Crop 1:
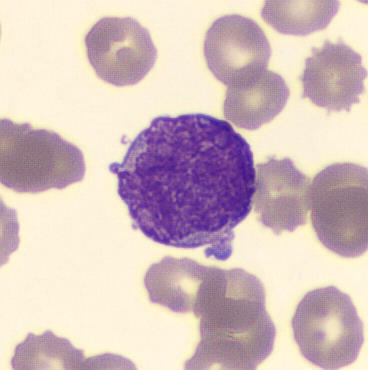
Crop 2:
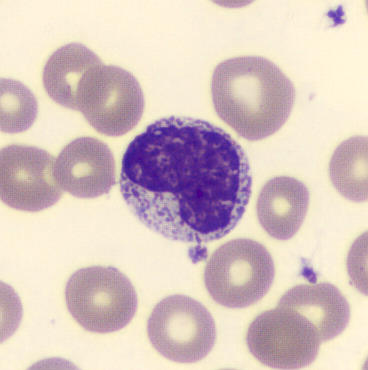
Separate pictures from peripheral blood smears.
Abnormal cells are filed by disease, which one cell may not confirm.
Crop 1: acute promyelocytic leukemia (AML-M3) cell
Crop 2: metamyelocyte